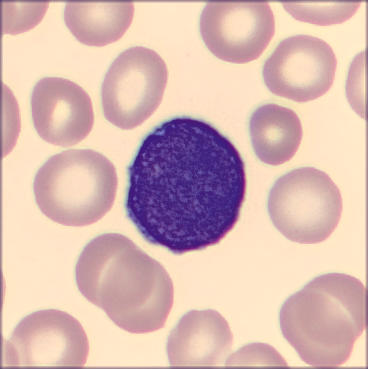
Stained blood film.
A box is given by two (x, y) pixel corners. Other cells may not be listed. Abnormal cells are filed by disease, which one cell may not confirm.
(122, 115)-(248, 255): Sézary cell